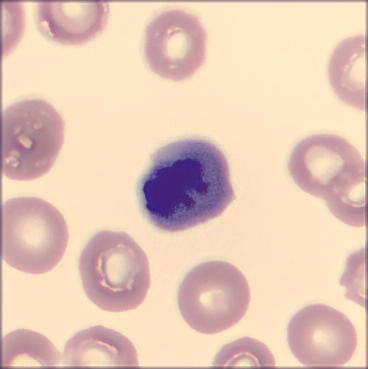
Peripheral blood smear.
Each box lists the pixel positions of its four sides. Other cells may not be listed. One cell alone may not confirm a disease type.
Erythroblast: left=136, top=135, right=233, bottom=234